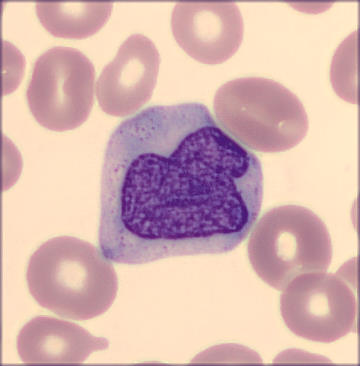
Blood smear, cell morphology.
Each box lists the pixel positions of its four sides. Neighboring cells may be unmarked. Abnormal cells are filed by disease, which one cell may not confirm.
left=95, top=99, right=261, bottom=265: monocyte